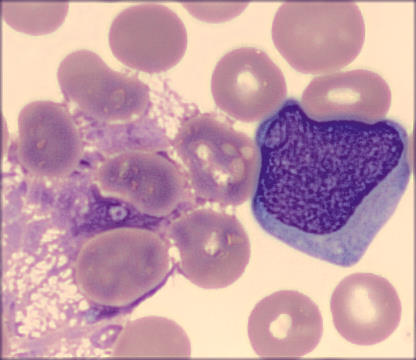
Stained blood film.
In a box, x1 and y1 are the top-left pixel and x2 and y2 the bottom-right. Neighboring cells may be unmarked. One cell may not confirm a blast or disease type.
Undifferentiated blast: x1=245 y1=75 x2=413 y2=269